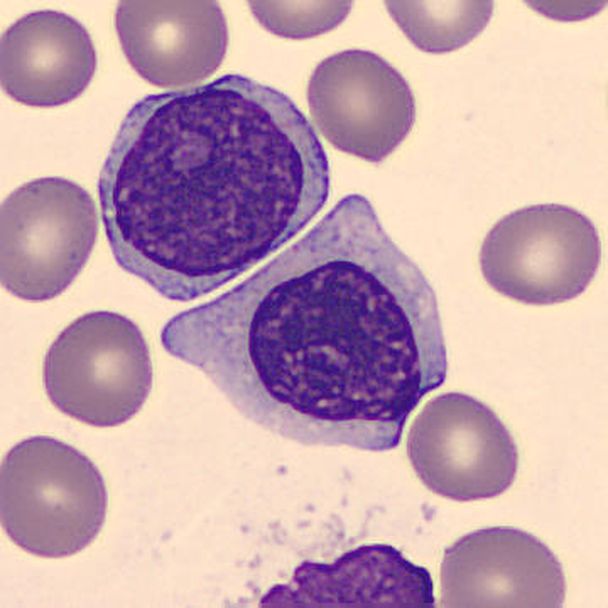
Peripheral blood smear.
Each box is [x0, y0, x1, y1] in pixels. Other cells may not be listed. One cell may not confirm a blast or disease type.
Marginal zone lymphoma cell: [96, 74, 333, 305]
Marginal zone lymphoma cell: [168, 194, 453, 452]